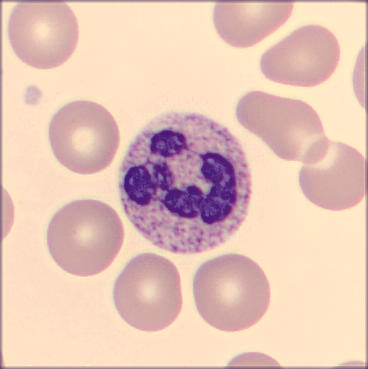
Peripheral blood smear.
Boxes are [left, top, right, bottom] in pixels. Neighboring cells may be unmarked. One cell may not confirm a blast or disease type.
[116, 107, 254, 256]: neutrophil